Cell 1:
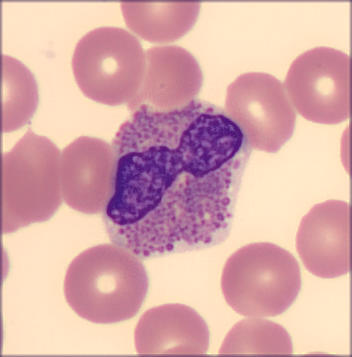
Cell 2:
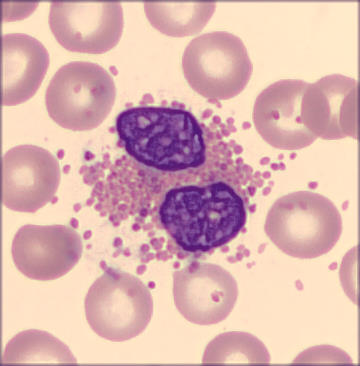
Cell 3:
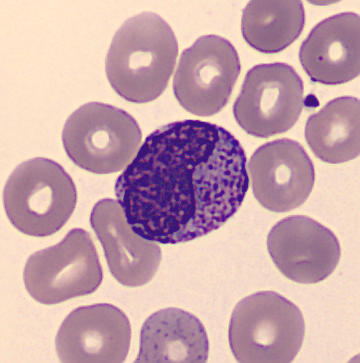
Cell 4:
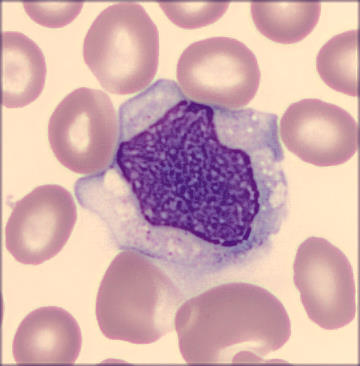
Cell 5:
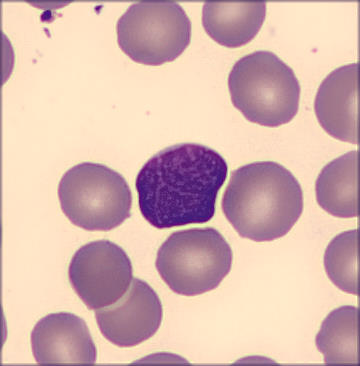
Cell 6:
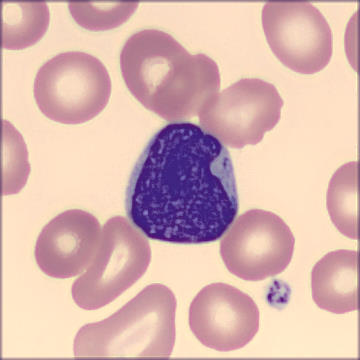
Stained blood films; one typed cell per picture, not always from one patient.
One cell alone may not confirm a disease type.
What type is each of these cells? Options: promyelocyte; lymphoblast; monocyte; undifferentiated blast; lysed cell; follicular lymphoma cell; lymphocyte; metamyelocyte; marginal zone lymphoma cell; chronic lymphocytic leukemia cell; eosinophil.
Cell 1: eosinophil
Cell 2: lysed cell
Cell 3: metamyelocyte
Cell 4: monocyte
Cell 5: follicular lymphoma cell
Cell 6: undifferentiated blast